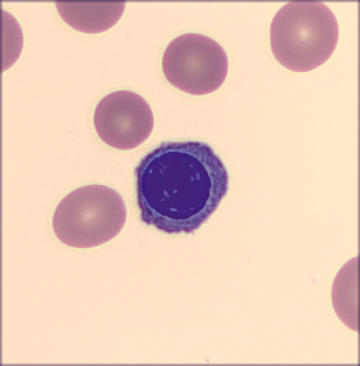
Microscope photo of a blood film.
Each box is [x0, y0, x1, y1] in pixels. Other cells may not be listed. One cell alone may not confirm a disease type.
Erythroblast: [132, 137, 229, 236]